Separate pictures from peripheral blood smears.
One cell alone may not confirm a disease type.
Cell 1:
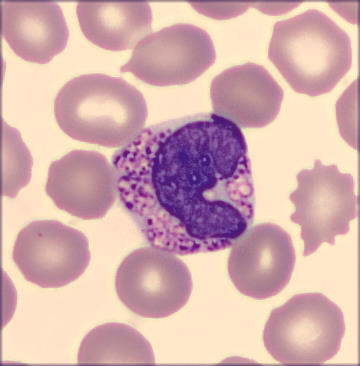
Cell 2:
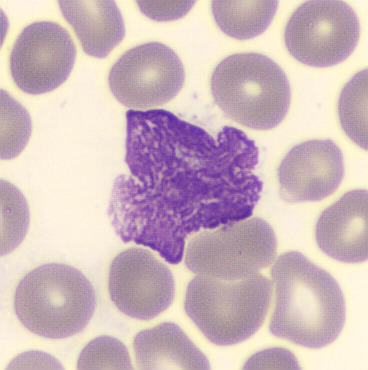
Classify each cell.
Cell 1: basophil
Cell 2: lysed cell